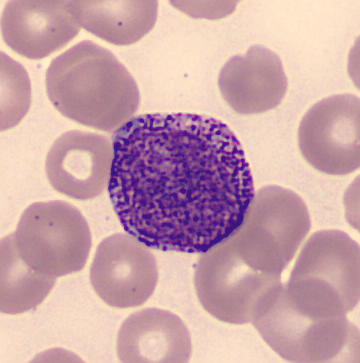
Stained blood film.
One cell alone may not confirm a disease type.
Classified as a myelocyte.